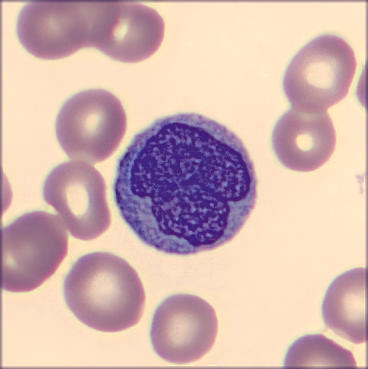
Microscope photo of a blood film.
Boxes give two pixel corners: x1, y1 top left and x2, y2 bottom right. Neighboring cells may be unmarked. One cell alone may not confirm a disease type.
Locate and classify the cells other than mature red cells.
Monocyte: x1=111 y1=108 x2=258 y2=256